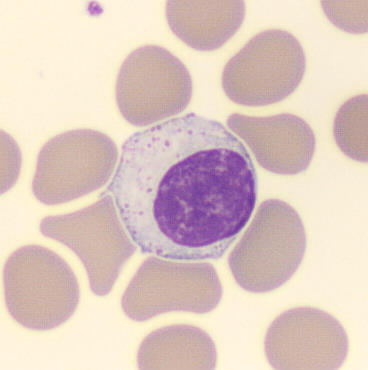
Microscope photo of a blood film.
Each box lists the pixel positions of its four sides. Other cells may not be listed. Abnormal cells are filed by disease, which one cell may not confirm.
left=110, top=110, right=259, bottom=262: large granular lymphocyte